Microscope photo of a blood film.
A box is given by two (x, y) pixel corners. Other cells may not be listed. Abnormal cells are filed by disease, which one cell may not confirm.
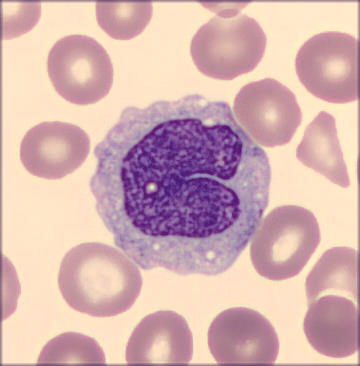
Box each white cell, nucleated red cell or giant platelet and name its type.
Monocyte: (87, 93)-(272, 277)